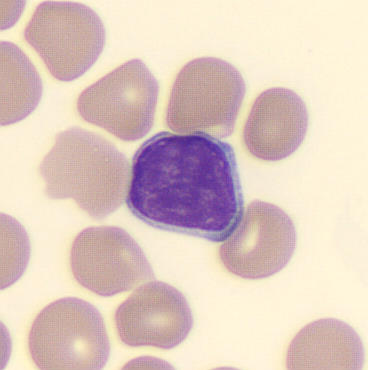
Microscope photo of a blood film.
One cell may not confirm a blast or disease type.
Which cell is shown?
Chronic lymphocytic leukemia cell.